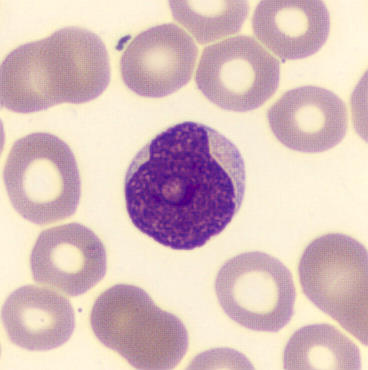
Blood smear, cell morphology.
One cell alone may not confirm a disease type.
This is a myeloblast.